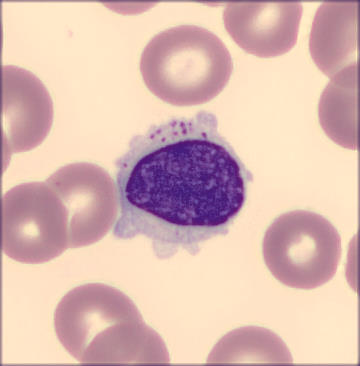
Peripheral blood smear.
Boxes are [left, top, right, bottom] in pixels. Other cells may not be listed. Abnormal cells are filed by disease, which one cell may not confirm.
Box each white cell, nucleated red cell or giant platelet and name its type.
Large granular lymphocyte: [113, 114, 249, 259]